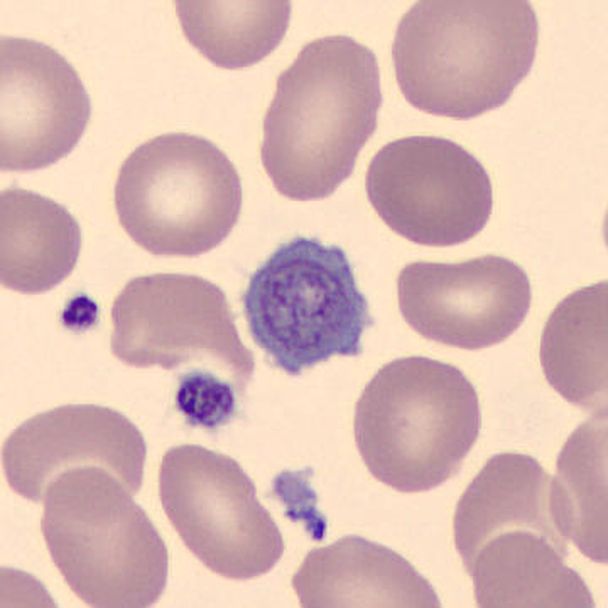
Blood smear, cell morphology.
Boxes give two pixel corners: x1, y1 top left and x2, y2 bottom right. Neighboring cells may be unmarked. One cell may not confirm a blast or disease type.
Giant platelet: x1=244 y1=234 x2=370 y2=373